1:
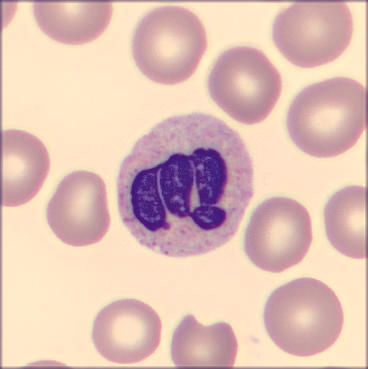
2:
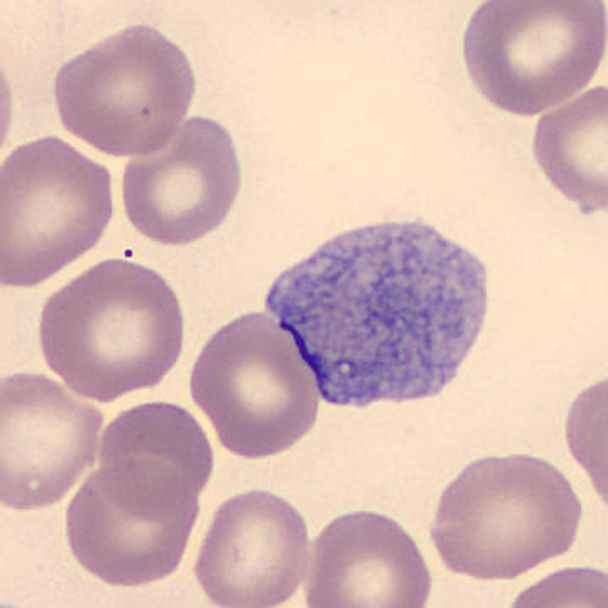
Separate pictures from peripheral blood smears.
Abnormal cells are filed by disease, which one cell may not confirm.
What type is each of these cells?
1: neutrophil
2: giant platelet